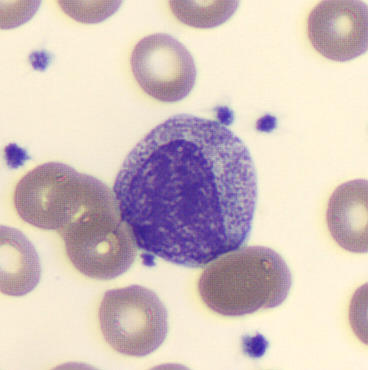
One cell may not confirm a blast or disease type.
Stained blood film.
Classified as a myelocyte.